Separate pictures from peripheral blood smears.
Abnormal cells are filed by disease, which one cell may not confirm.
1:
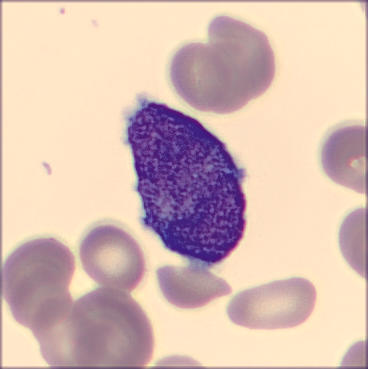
Acute promyelocytic leukemia (AML-M3) cell.
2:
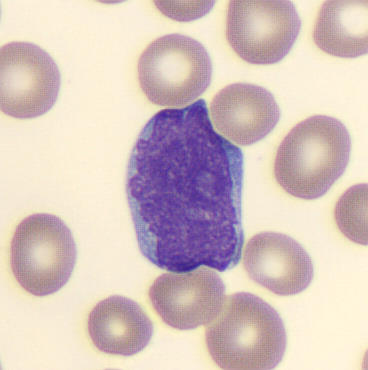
Undifferentiated blast.
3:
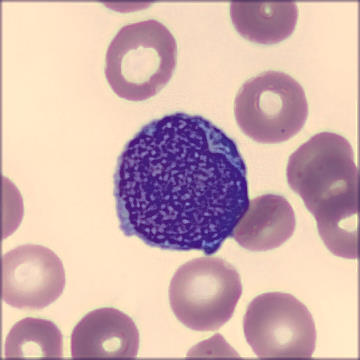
Undifferentiated blast.
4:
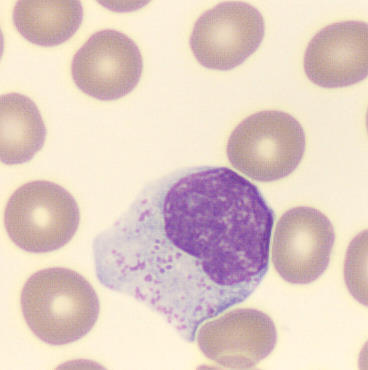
Large granular lymphocyte.